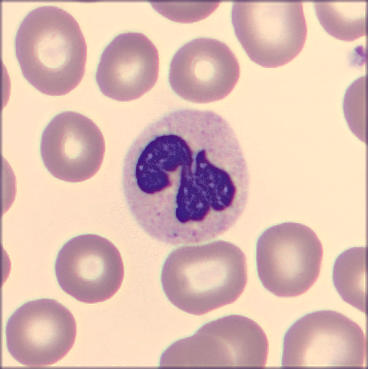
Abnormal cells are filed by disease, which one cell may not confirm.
Microscope photo of a blood film.
Classified as a neutrophil.